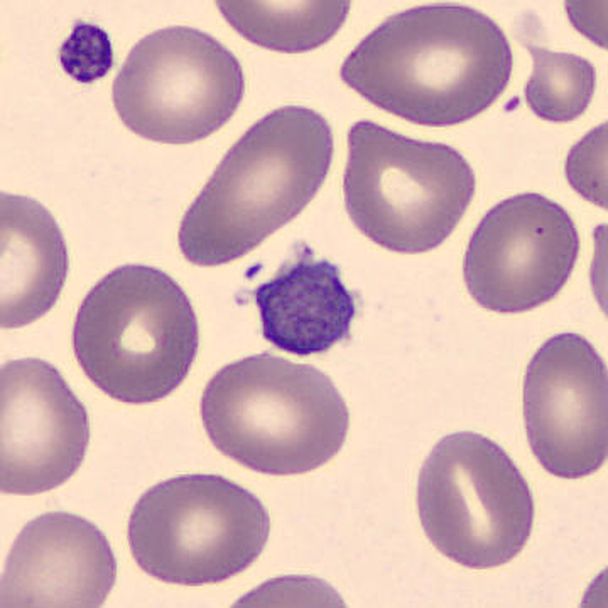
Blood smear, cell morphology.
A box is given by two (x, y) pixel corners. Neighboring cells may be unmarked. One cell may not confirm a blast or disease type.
(253, 254)-(358, 357): giant platelet